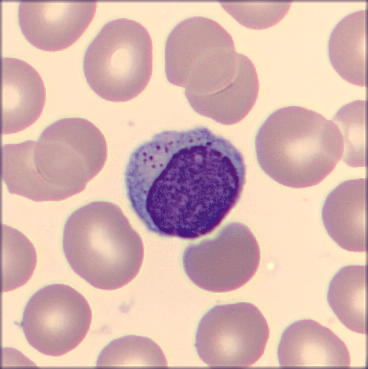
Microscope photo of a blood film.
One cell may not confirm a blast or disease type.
Cell type: large granular lymphocyte.